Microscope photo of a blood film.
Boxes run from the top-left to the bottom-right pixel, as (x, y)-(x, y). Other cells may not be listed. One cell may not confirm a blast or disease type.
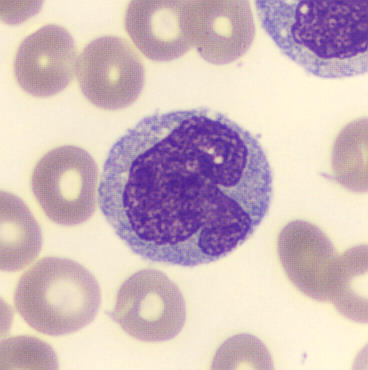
(93, 104)-(277, 270): monocyte